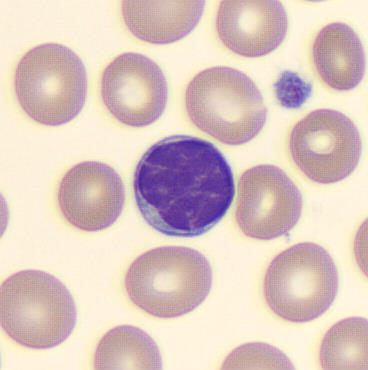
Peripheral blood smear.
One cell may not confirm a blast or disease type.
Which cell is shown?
The cell is a chronic lymphocytic leukemia cell.